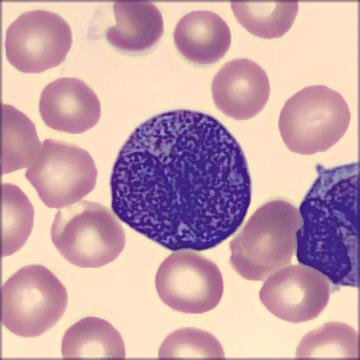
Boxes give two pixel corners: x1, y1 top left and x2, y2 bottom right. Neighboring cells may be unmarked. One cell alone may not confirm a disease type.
Blood smear, cell morphology.
Acute promyelocytic leukemia (AML-M3) cell: x1=108 y1=105 x2=254 y2=251